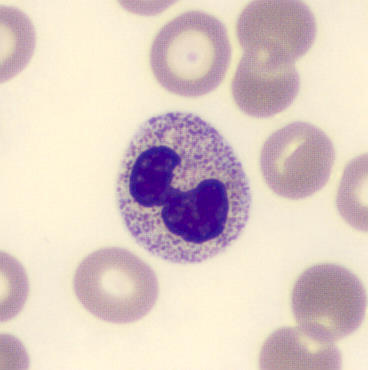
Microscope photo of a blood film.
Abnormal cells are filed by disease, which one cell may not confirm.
The cell is a neutrophil.